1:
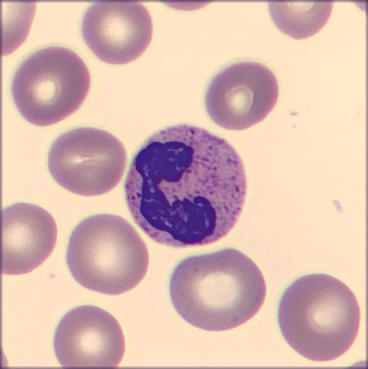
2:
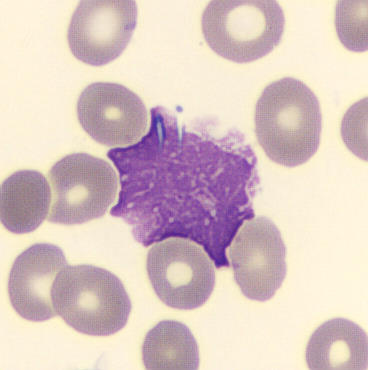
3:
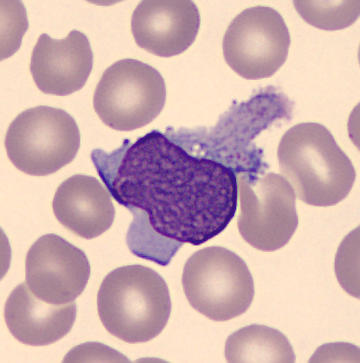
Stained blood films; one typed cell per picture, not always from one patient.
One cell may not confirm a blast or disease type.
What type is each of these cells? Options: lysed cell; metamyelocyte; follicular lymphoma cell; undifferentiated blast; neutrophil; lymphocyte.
1: neutrophil
2: lysed cell
3: lymphocyte